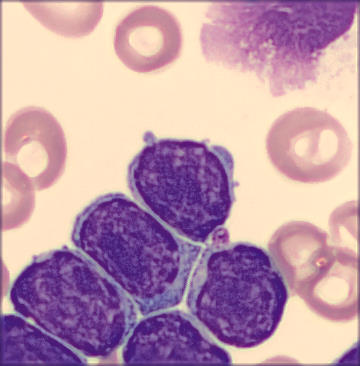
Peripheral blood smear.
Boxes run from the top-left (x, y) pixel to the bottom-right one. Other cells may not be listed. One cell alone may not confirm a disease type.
Chronic lymphocytic leukemia cell: (127, 134) to (237, 240)
Chronic lymphocytic leukemia cell: (187, 238) to (287, 349)
Chronic lymphocytic leukemia cell: (321, 332) to (359, 366)
3 cells are marked: chronic lymphocytic leukemia cell (3).